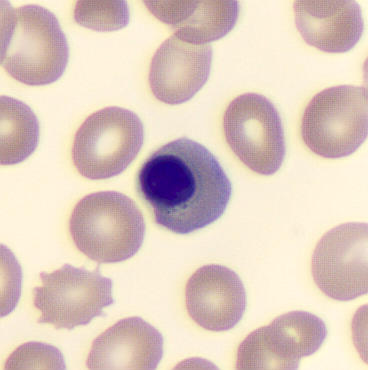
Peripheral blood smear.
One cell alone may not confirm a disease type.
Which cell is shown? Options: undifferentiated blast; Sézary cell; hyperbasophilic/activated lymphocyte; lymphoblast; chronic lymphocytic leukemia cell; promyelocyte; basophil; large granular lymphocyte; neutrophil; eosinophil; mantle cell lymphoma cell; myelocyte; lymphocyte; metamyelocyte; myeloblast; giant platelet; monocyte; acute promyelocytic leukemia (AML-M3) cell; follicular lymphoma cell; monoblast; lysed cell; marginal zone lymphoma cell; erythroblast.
The cell is an erythroblast.